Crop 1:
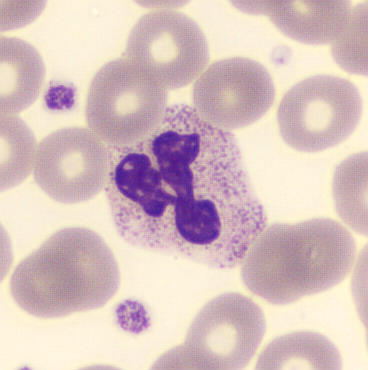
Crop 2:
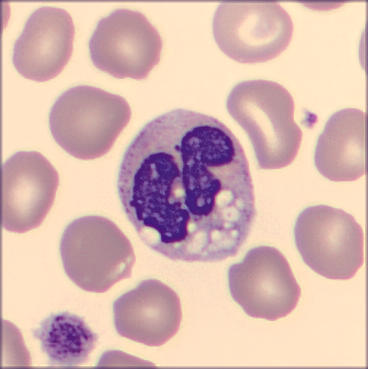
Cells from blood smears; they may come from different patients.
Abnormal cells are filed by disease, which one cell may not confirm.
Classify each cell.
Crop 1: neutrophil
Crop 2: neutrophil